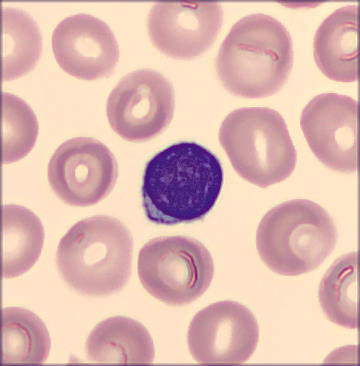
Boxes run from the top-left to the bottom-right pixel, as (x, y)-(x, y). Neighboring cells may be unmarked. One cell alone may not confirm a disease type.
Stained blood film.
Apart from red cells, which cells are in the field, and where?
Lymphocyte: (138, 139)-(225, 225)